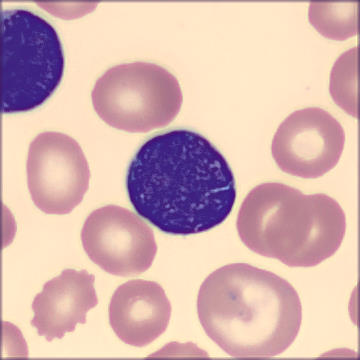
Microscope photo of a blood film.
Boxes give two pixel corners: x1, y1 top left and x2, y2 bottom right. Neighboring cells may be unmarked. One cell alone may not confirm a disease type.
Undifferentiated blast: x1=124 y1=127 x2=237 y2=235